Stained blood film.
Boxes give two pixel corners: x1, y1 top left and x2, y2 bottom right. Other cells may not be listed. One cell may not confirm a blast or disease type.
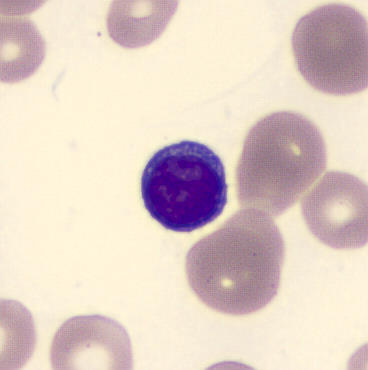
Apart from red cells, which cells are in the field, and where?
Lymphocyte: x1=138 y1=137 x2=229 y2=234